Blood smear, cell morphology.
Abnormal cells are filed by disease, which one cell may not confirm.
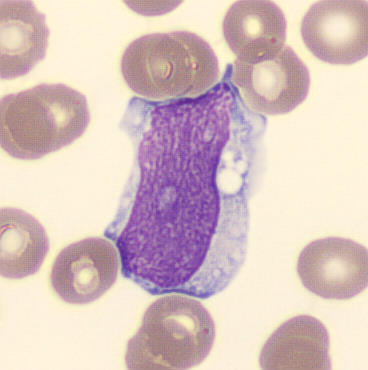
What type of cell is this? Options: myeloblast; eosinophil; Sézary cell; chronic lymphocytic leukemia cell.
This is a myeloblast.